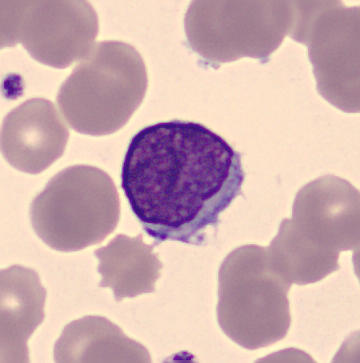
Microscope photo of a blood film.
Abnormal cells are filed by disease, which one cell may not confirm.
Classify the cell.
This is a Sézary cell.